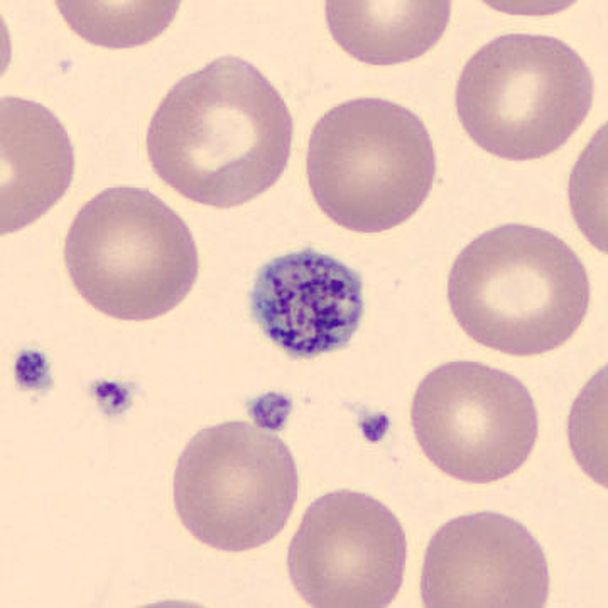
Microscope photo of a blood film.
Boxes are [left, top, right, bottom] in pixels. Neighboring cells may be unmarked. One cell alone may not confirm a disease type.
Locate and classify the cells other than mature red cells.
Giant platelet: [230, 253, 394, 365]